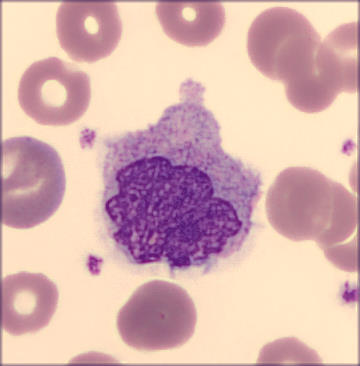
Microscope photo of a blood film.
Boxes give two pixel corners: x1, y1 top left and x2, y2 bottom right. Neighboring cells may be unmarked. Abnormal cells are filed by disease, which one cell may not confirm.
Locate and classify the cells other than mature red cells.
Monocyte: x1=93 y1=98 x2=260 y2=279